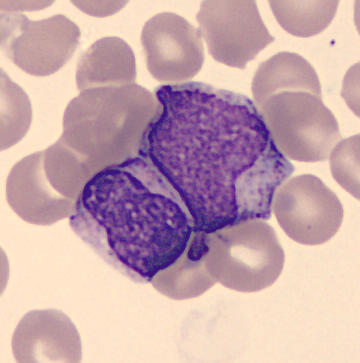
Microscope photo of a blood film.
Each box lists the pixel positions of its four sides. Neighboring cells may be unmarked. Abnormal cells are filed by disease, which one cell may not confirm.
Metamyelocyte: left=58, top=151, right=276, bottom=363
Myelocyte: left=159, top=80, right=289, bottom=236